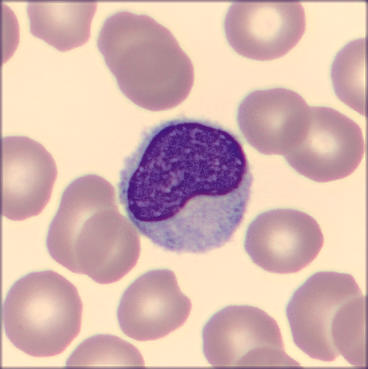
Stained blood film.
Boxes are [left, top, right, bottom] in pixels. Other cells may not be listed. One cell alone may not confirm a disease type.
Lymphocyte: [117, 116, 255, 258]